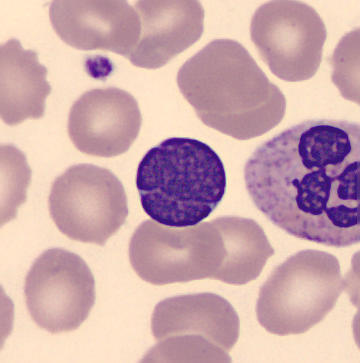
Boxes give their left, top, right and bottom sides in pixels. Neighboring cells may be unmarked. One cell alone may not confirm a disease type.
Stained blood film.
left=133, top=134, right=227, bottom=226: follicular lymphoma cell